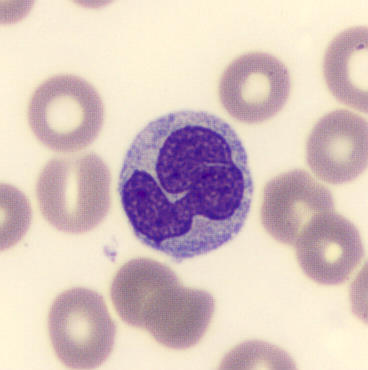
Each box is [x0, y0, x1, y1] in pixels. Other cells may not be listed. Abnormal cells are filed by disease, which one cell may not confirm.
Blood smear, cell morphology.
[115, 107, 258, 261]: monocyte